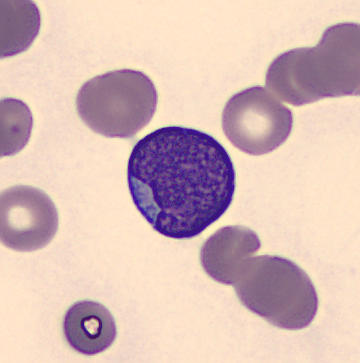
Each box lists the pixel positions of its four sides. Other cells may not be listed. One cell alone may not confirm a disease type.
Microscope photo of a blood film.
Lymphoblast: left=125, top=123, right=237, bottom=239